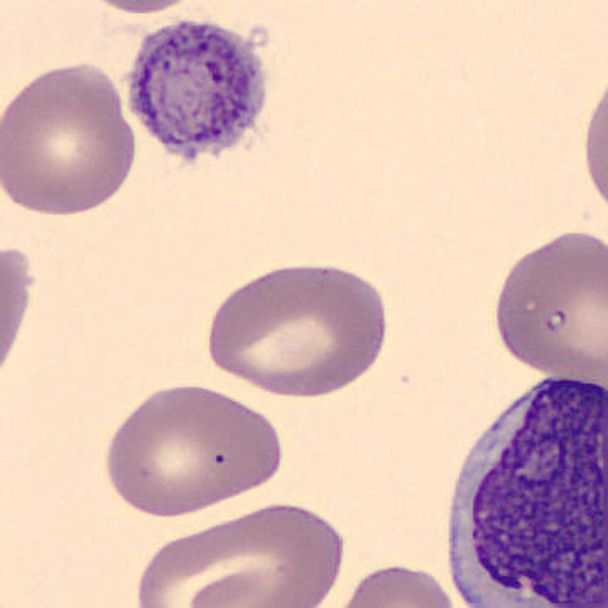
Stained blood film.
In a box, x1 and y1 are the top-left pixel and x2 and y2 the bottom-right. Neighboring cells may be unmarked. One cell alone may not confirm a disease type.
x1=129 y1=17 x2=267 y2=158: giant platelet